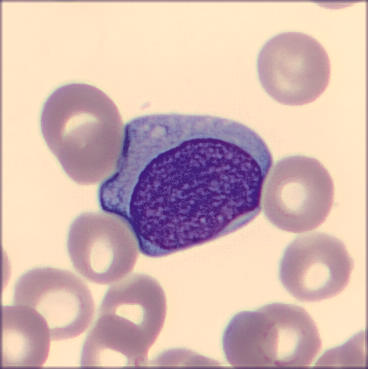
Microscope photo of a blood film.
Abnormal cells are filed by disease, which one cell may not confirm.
Myeloblast.